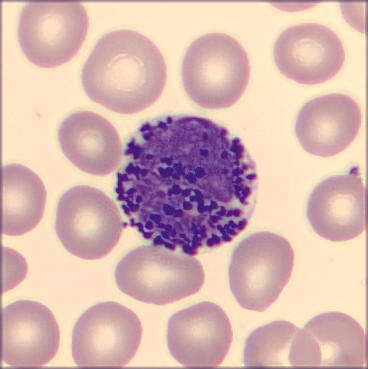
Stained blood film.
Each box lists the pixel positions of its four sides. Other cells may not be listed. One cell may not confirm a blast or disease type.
Basophil: left=112, top=112, right=259, bottom=258